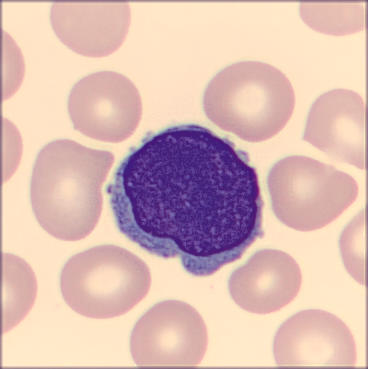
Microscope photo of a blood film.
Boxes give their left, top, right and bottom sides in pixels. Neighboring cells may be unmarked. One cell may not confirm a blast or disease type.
Sézary cell: left=107, top=121, right=263, bottom=275